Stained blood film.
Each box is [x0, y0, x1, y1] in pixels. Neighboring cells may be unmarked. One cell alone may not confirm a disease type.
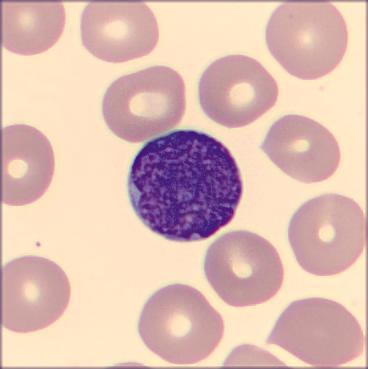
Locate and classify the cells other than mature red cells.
Lymphoblast: [126, 127, 243, 243]